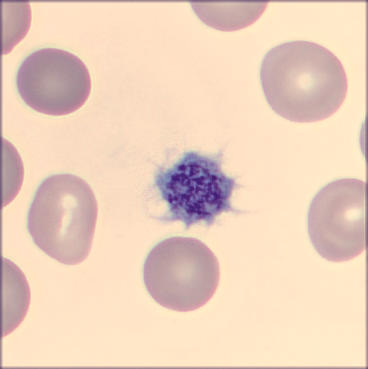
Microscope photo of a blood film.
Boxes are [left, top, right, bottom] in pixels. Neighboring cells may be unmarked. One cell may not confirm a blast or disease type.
Giant platelet: [143, 152, 239, 229]